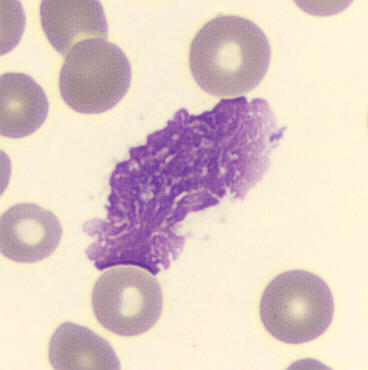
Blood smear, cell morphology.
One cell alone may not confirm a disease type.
Lysed cell.